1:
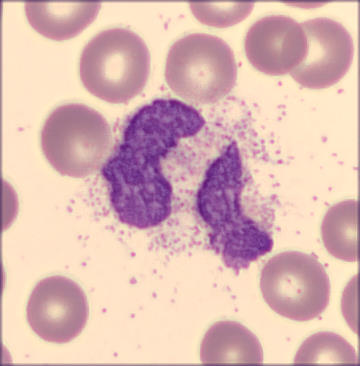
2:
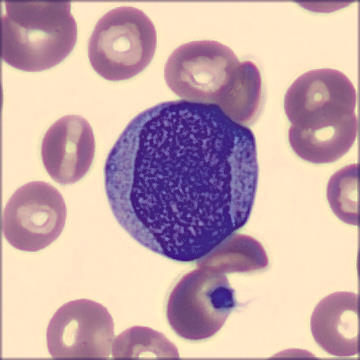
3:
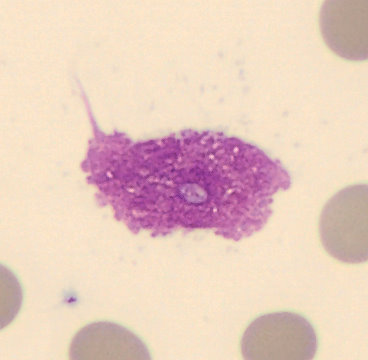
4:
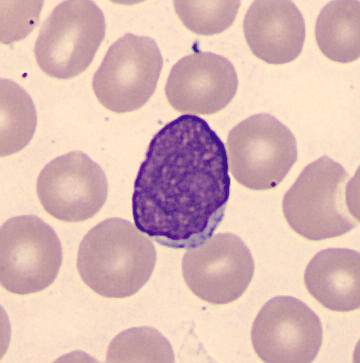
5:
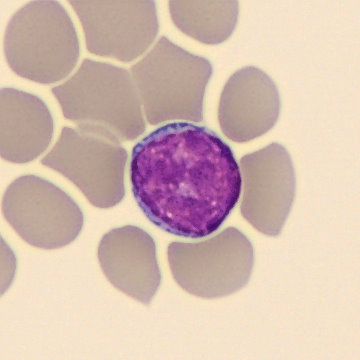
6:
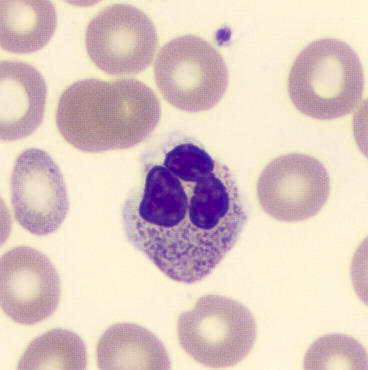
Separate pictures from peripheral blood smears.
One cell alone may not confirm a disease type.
1: lysed cell
2: acute promyelocytic leukemia (AML-M3) cell
3: lysed cell
4: mantle cell lymphoma cell
5: chronic lymphocytic leukemia cell
6: neutrophil